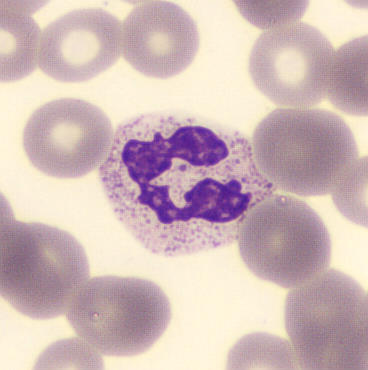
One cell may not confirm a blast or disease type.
Stained blood film.
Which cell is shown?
Neutrophil.